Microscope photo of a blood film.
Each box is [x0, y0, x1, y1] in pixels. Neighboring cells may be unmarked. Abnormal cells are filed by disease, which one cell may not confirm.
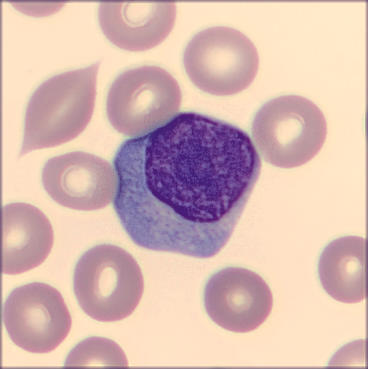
[110, 107, 261, 258]: hyperbasophilic/activated lymphocyte